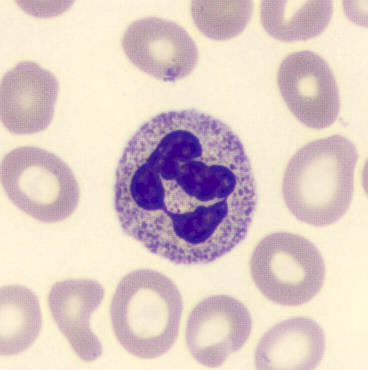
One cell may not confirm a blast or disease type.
Stained blood film.
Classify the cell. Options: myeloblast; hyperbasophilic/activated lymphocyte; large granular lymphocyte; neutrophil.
This is a neutrophil.